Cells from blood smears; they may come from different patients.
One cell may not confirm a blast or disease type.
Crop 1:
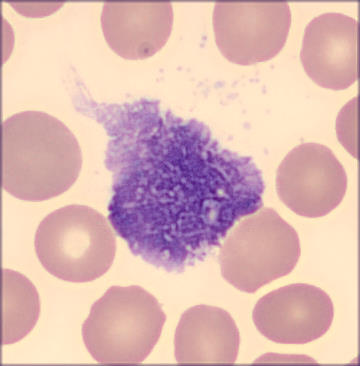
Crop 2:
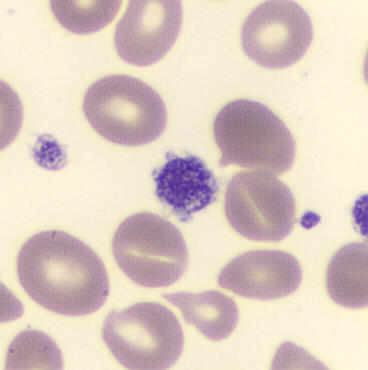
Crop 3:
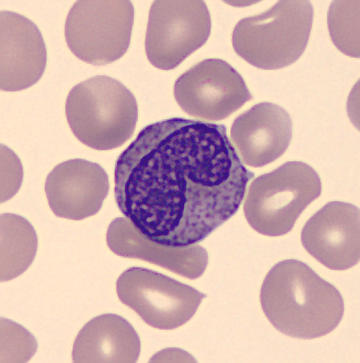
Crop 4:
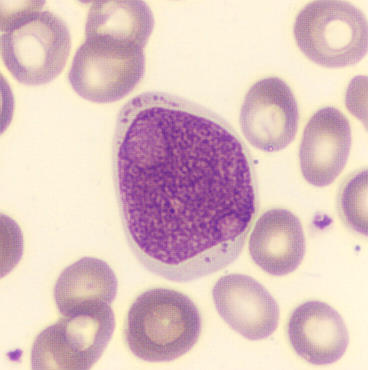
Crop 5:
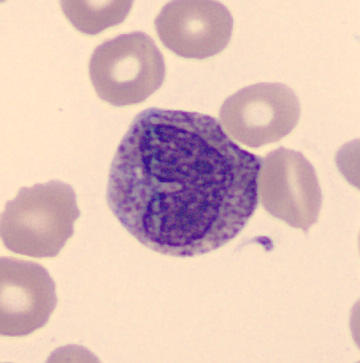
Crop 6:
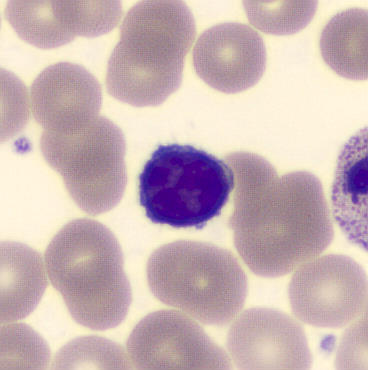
Crop 1: lysed cell
Crop 2: giant platelet
Crop 3: metamyelocyte
Crop 4: lymphoblast
Crop 5: metamyelocyte
Crop 6: lymphocyte